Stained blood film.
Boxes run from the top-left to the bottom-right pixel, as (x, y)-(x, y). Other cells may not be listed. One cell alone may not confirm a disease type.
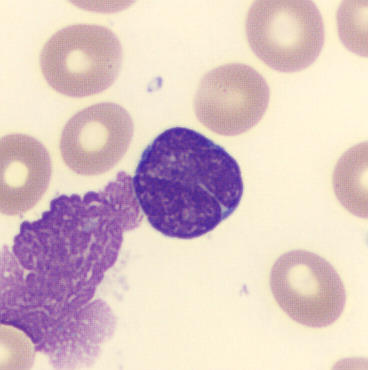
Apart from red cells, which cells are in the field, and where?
Lysed cell: (13, 171)-(132, 366)
Mantle cell lymphoma cell: (130, 122)-(246, 241)